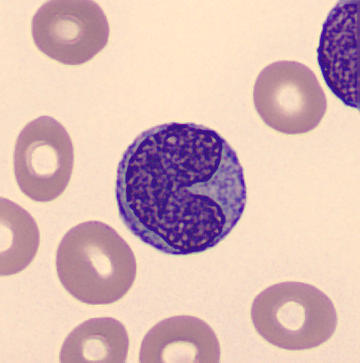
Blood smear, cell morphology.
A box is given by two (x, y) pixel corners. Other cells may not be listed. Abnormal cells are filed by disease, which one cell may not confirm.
Monoblast: (112, 119)-(247, 257)